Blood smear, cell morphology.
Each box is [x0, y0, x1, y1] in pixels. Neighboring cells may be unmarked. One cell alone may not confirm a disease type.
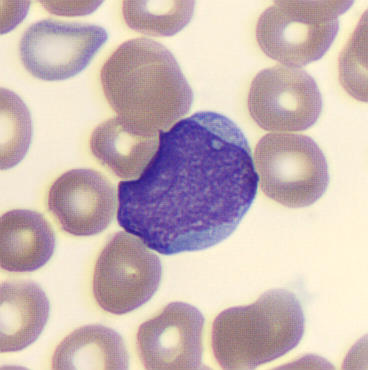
Undifferentiated blast: [114, 107, 262, 257]